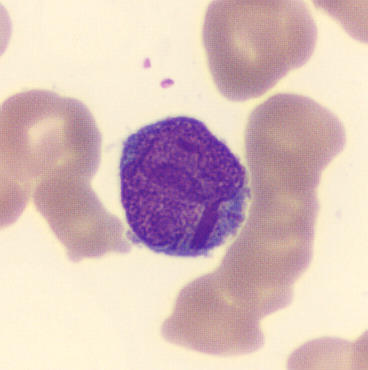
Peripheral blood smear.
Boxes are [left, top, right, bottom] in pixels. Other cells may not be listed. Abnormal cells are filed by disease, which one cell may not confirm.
[115, 113, 249, 260]: acute promyelocytic leukemia (AML-M3) cell